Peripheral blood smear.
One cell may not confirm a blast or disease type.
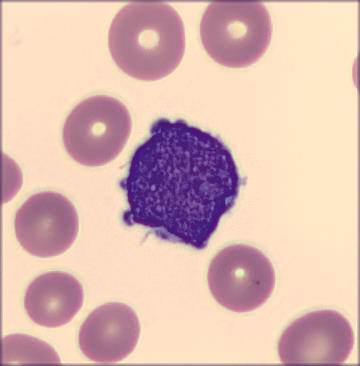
Lymphoblast.